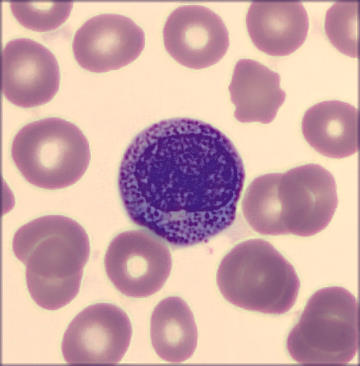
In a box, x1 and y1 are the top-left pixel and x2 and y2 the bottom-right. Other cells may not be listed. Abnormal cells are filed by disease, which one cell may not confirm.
Stained blood film.
x1=115 y1=115 x2=247 y2=248: myelocyte